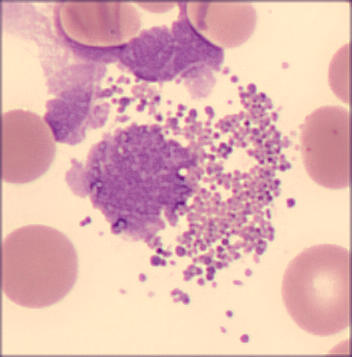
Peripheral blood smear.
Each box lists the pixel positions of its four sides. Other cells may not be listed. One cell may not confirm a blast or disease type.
Eosinophil: left=79, top=115, right=205, bottom=249
Eosinophil: left=118, top=21, right=225, bottom=87